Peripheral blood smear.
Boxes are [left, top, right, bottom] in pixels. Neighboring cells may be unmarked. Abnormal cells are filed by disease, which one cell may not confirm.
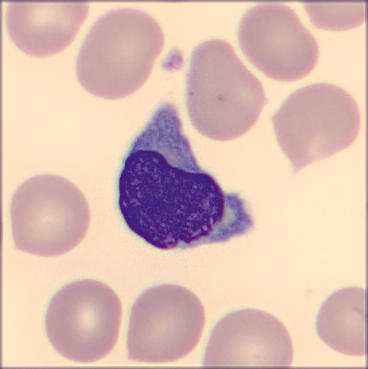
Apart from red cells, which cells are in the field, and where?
Lymphocyte: [113, 99, 246, 254]